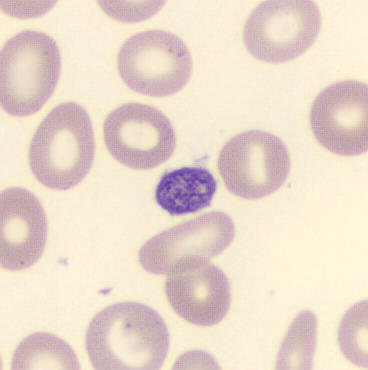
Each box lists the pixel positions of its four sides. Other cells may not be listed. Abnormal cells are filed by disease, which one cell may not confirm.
Peripheral blood smear.
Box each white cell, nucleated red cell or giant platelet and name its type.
Giant platelet: left=140, top=159, right=237, bottom=219